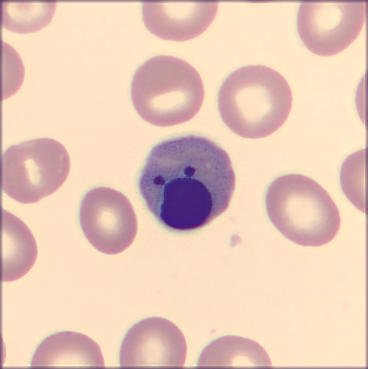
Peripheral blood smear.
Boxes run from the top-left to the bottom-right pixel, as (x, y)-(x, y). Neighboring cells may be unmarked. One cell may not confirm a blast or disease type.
Erythroblast: (137, 133)-(236, 231)